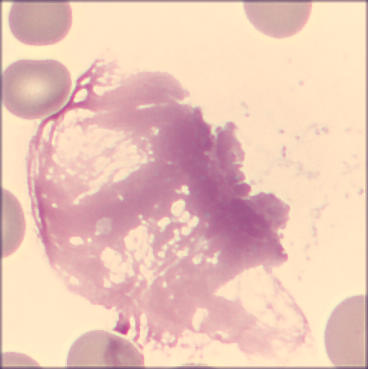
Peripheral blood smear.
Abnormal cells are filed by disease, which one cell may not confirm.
Cell type: lysed cell.